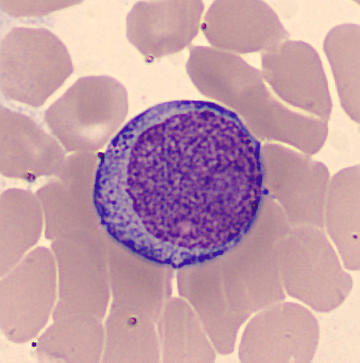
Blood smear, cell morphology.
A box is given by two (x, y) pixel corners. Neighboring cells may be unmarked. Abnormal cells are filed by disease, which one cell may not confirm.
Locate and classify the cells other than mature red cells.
Monoblast: (91, 98)-(263, 271)